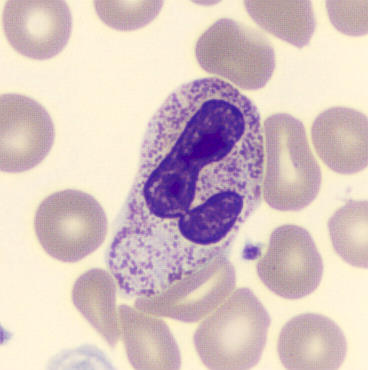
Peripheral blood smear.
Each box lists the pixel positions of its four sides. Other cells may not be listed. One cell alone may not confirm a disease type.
Neutrophil: left=107, top=73, right=263, bottom=316